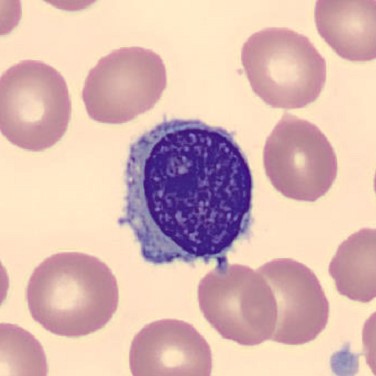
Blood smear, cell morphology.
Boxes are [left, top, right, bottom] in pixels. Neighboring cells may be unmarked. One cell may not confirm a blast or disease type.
Lymphocyte: [119, 118, 257, 266]